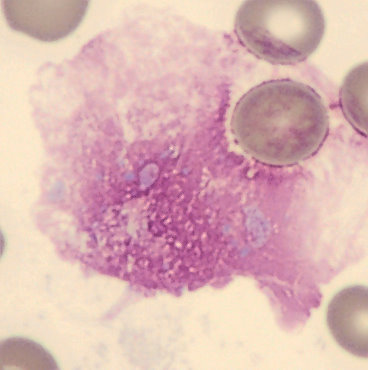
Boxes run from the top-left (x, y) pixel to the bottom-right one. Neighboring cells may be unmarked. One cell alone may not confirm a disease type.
Microscope photo of a blood film.
Lysed cell: (39, 4) to (334, 319)